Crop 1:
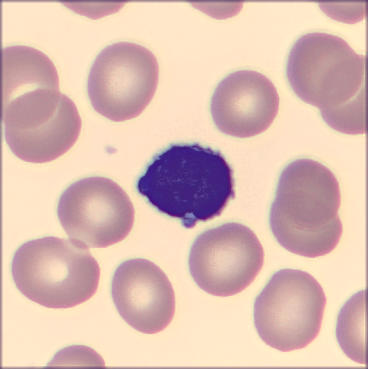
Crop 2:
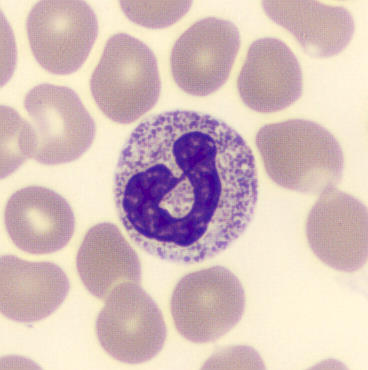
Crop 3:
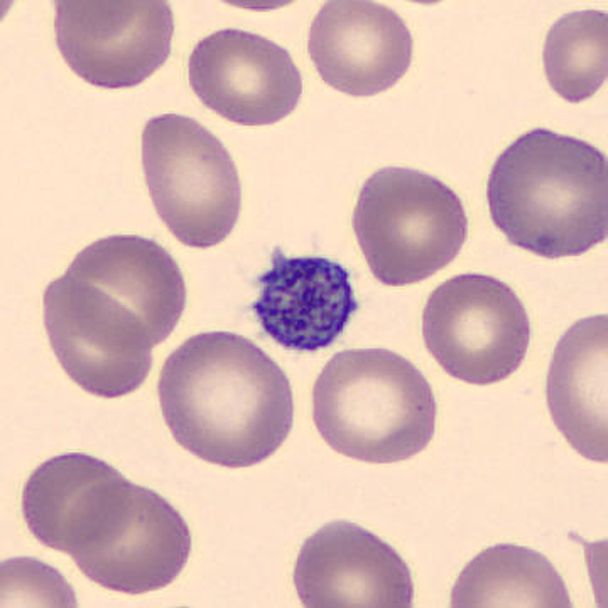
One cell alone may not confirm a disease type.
Separate pictures from peripheral blood smears.
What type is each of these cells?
Crop 1: lymphocyte
Crop 2: neutrophil
Crop 3: giant platelet